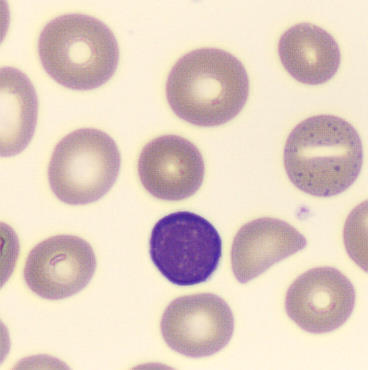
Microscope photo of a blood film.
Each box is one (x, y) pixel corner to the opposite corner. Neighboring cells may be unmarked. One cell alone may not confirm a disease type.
Follicular lymphoma cell: (146, 208) to (224, 288)